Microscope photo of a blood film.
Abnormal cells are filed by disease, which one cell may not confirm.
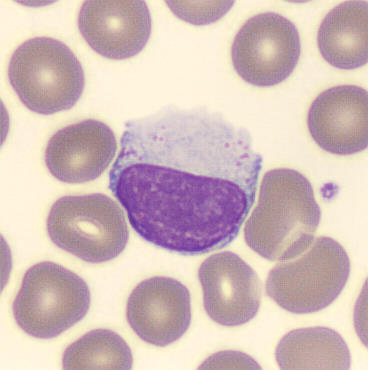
Large granular lymphocyte.